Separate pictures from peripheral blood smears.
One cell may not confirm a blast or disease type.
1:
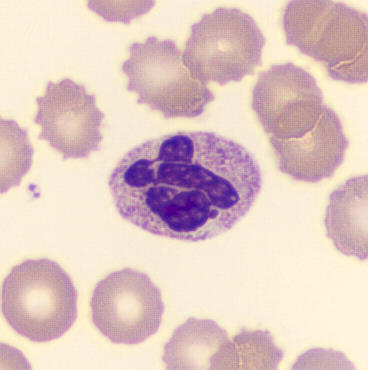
Neutrophil.
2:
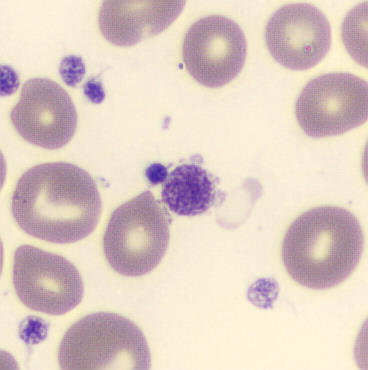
Giant platelet.